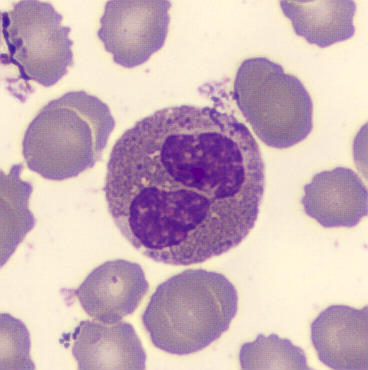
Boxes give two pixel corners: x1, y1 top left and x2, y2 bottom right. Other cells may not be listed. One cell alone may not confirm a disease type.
Microscope photo of a blood film.
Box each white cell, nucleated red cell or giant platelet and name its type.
Eosinophil: x1=102 y1=102 x2=268 y2=268